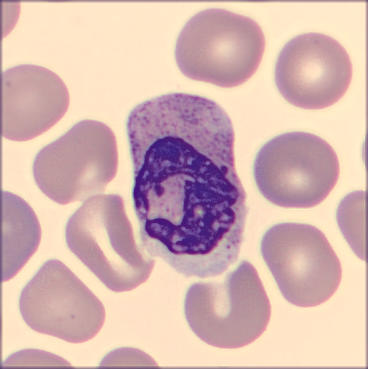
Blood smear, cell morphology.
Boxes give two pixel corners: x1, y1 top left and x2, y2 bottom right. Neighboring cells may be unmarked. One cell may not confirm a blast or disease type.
x1=124 y1=90 x2=248 y2=277: neutrophil